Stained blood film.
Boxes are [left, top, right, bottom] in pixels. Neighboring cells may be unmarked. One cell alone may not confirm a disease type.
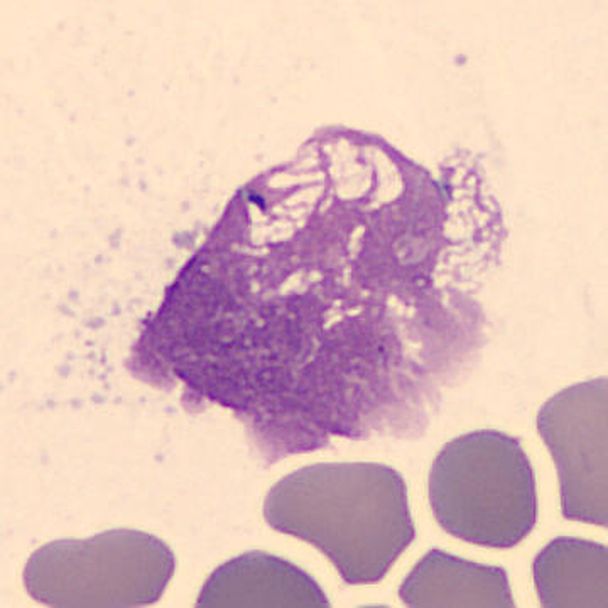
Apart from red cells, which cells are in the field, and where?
Lysed cell: [140, 119, 504, 467]